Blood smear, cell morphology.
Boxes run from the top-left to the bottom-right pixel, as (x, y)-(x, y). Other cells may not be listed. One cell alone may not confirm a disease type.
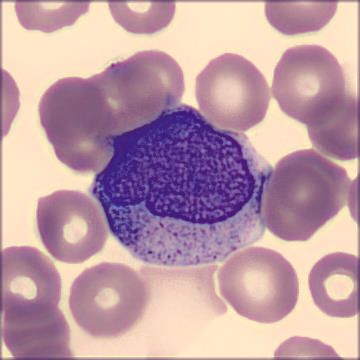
Acute promyelocytic leukemia (AML-M3) cell: (89, 103)-(270, 266)